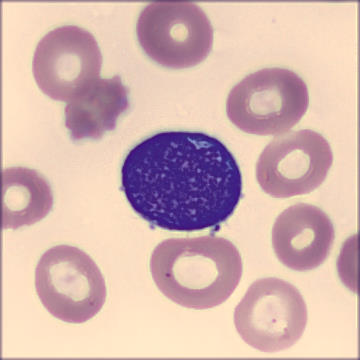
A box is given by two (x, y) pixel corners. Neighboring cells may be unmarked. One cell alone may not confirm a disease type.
Microscope photo of a blood film.
Undifferentiated blast: (120, 128)-(244, 235)